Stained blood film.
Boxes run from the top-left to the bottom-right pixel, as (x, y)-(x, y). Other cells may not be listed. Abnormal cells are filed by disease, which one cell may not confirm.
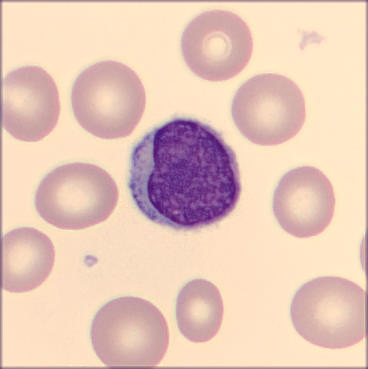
Marginal zone lymphoma cell: (127, 115)-(241, 230)